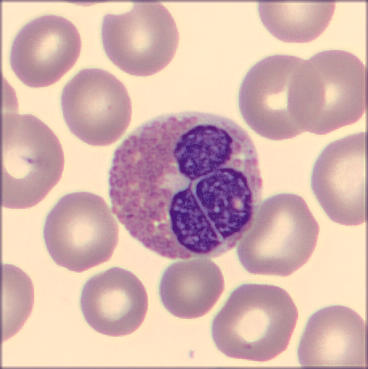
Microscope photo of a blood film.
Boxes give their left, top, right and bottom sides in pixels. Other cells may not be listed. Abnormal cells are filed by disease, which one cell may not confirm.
Eosinophil: left=107, top=107, right=263, bottom=259